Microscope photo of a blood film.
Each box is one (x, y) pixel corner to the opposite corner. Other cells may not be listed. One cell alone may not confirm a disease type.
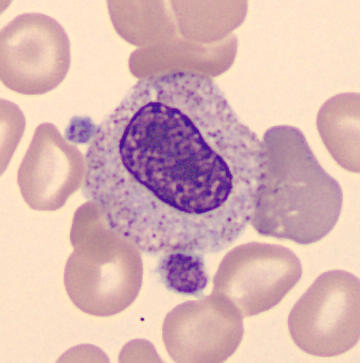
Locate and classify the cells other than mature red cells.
Metamyelocyte: (83, 69) to (264, 254)